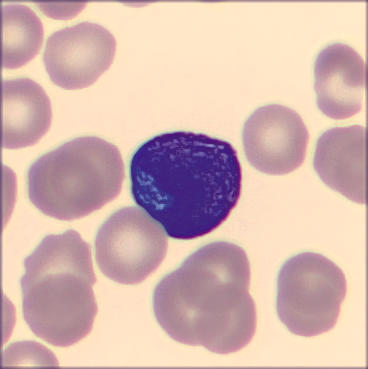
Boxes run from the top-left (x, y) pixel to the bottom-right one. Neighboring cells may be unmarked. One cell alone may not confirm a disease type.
Blood smear, cell morphology.
Lymphoblast: (128, 127) to (243, 239)